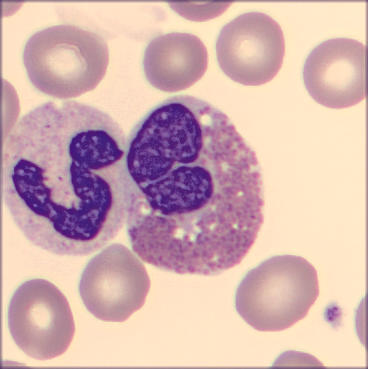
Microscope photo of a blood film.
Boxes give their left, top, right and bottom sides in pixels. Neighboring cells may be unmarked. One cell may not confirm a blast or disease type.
Neutrophil: left=0, top=99, right=132, bottom=258
Eosinophil: left=121, top=95, right=265, bottom=277